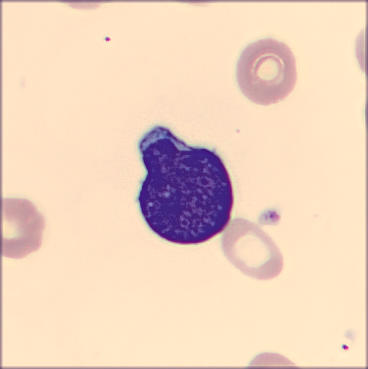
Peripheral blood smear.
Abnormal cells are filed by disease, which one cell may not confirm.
This is a lymphoblast.